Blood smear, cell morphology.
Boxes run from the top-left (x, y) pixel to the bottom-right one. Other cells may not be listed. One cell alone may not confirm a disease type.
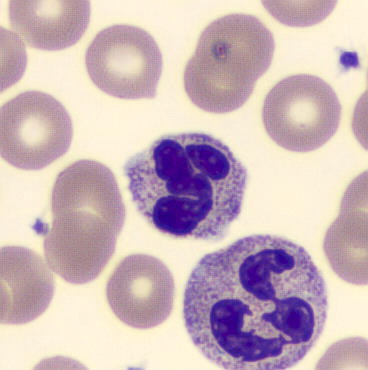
(124, 126) to (250, 241): neutrophil
(178, 231) to (330, 370): neutrophil